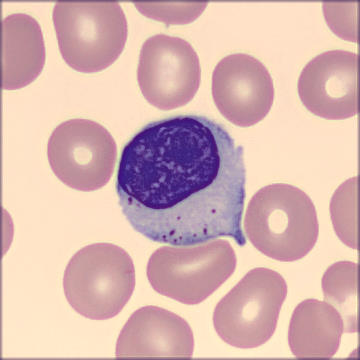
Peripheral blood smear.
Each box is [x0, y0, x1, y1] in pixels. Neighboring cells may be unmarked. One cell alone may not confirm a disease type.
[114, 113, 249, 248]: large granular lymphocyte